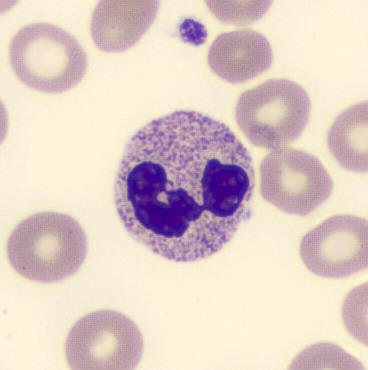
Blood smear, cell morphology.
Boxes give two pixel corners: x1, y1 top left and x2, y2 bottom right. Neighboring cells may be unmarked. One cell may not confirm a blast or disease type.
Neutrophil: x1=112 y1=108 x2=256 y2=264